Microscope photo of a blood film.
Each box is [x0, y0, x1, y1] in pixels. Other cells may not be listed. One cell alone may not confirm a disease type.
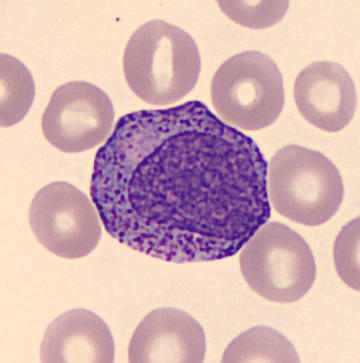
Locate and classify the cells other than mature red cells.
Promyelocyte: [88, 99, 271, 266]